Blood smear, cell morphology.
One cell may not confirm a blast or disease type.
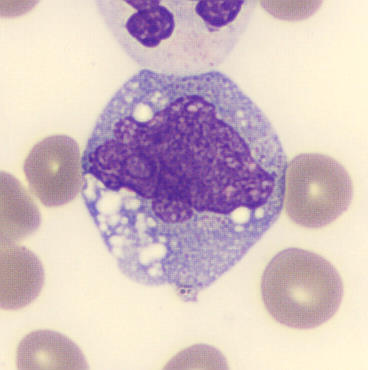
Classified as a monocyte.